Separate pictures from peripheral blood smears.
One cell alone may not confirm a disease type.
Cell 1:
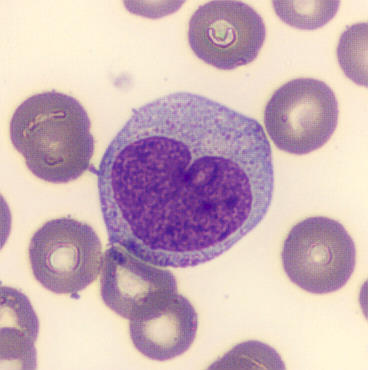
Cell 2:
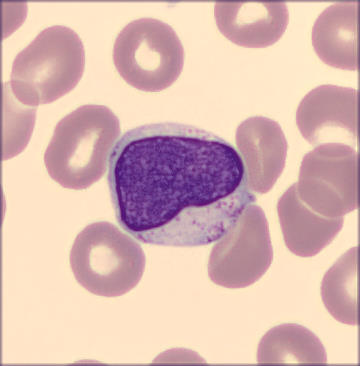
Cell 1: monoblast
Cell 2: large granular lymphocyte